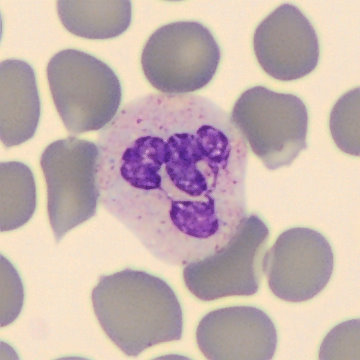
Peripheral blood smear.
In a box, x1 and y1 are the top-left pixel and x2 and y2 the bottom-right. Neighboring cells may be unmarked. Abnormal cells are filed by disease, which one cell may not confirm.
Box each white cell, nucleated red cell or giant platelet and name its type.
Neutrophil: x1=92 y1=91 x2=260 y2=274